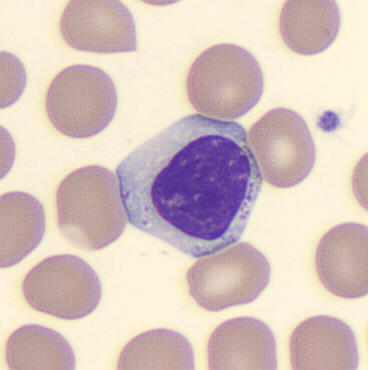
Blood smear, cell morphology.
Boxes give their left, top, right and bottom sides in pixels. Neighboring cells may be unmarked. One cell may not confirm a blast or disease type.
Large granular lymphocyte: left=115, top=111, right=264, bottom=260